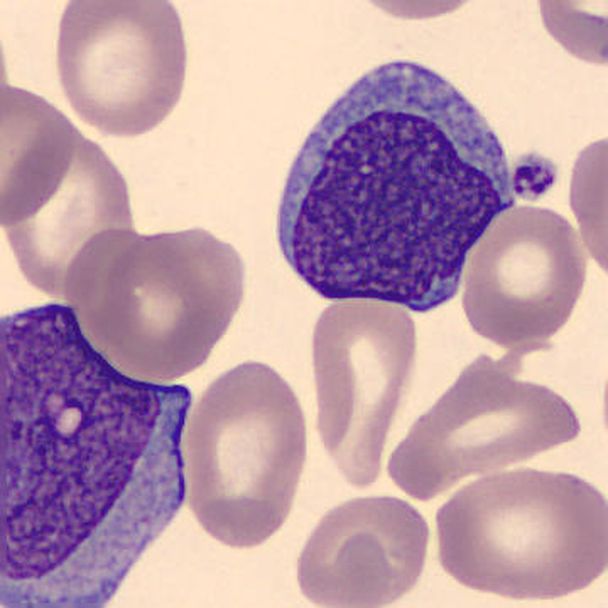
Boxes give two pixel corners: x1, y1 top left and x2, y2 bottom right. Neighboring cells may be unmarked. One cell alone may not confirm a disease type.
Stained blood film.
Myeloblast: x1=0 y1=292 x2=229 y2=604
Myeloblast: x1=275 y1=57 x2=511 y2=316